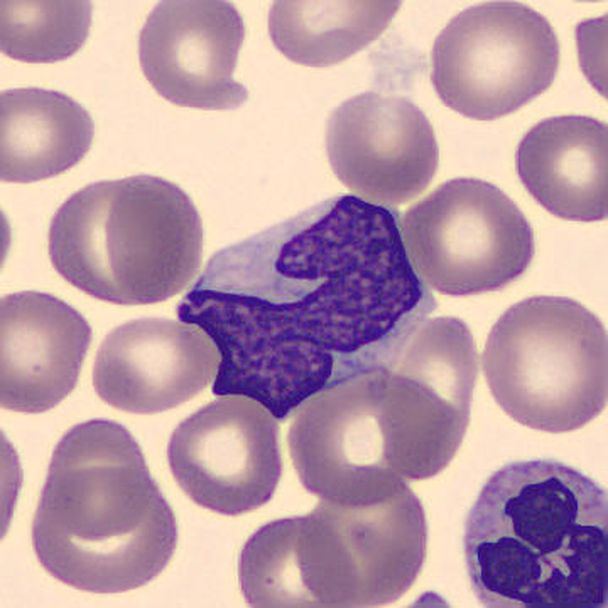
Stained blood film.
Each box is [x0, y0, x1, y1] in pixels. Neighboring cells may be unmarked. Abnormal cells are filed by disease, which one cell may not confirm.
[177, 193, 436, 422]: monocyte